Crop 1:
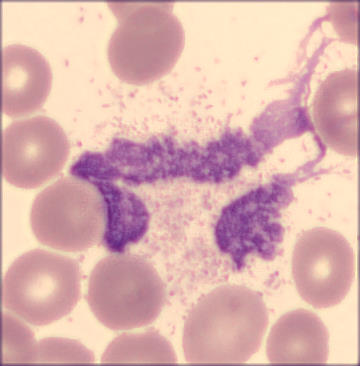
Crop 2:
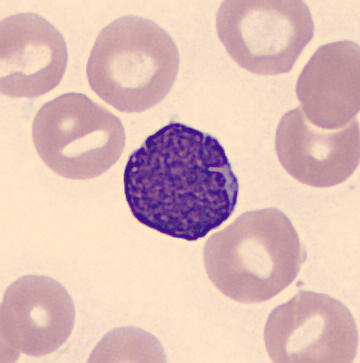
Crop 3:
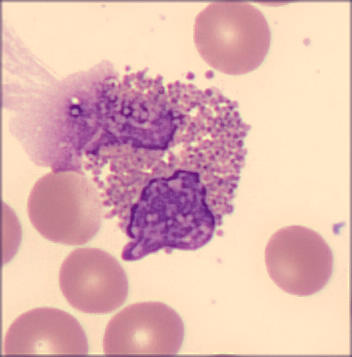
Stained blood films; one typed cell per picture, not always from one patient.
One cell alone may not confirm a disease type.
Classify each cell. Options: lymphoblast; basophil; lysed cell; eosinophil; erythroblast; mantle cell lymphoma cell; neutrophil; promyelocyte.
Crop 1: lysed cell
Crop 2: mantle cell lymphoma cell
Crop 3: eosinophil